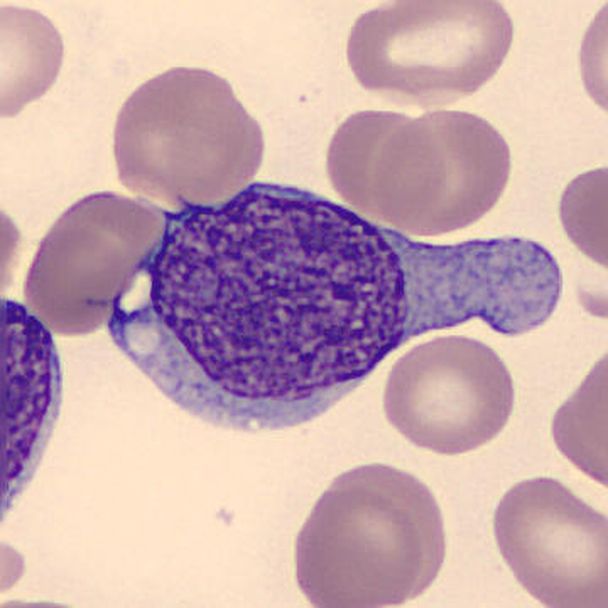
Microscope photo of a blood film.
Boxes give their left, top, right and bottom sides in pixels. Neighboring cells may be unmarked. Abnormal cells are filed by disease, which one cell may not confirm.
Myeloblast: left=115, top=178, right=415, bottom=436